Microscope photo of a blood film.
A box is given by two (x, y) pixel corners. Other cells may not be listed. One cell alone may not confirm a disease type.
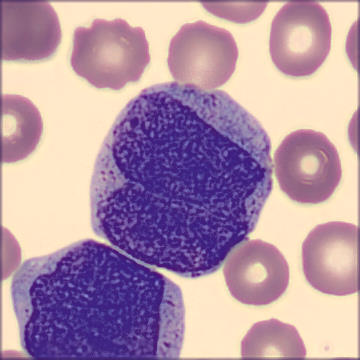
Acute promyelocytic leukemia (AML-M3) cell: (9, 253)-(182, 360)
Acute promyelocytic leukemia (AML-M3) cell: (87, 78)-(274, 279)